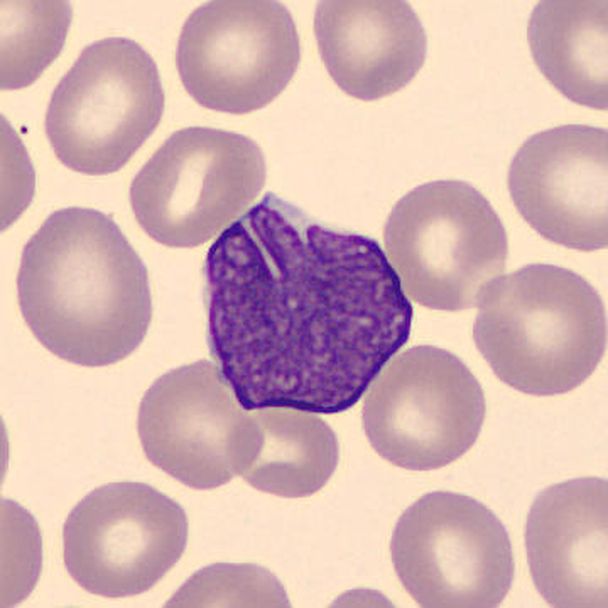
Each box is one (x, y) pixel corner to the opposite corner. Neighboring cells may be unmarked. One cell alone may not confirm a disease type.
Microscope photo of a blood film.
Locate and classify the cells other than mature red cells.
Follicular lymphoma cell: (201, 189) to (414, 419)